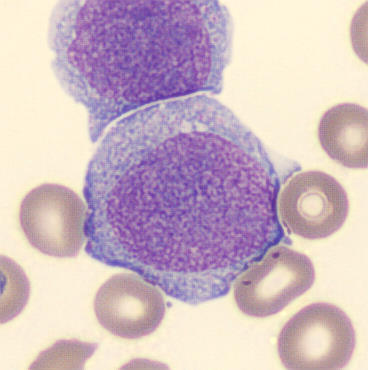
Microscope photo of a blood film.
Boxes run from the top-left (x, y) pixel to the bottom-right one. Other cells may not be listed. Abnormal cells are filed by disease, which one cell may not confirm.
Monoblast: (40, 0) to (246, 89)
Monoblast: (79, 91) to (282, 305)